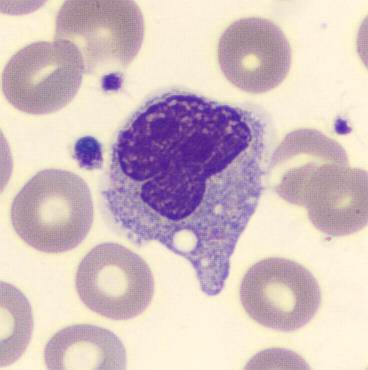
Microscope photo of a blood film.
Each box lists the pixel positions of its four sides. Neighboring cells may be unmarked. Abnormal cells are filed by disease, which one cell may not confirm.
Monocyte: left=99, top=85, right=267, bottom=297